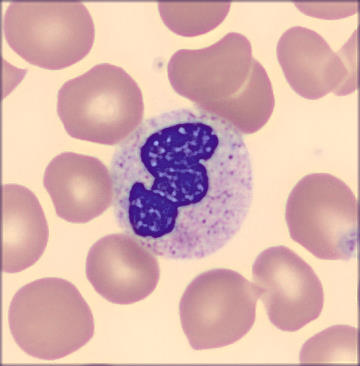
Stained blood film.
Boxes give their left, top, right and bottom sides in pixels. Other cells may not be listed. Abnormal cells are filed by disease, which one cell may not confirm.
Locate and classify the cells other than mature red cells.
Neutrophil: left=110, top=106, right=254, bottom=262